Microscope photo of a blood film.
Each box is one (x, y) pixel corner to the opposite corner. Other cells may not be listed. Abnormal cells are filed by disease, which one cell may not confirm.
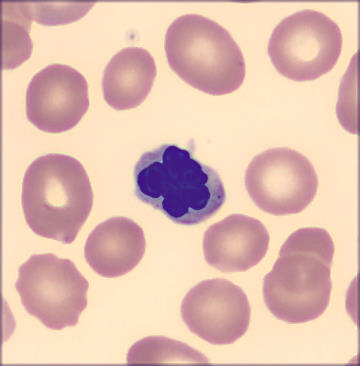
Erythroblast: (129, 141) to (226, 225)